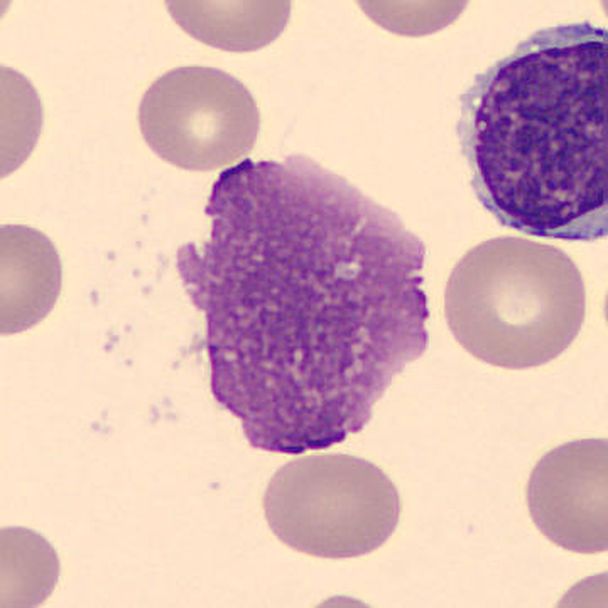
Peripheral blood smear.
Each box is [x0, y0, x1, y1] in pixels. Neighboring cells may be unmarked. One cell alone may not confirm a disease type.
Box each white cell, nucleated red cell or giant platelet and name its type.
Lysed cell: [175, 157, 430, 455]
Lymphocyte: [465, 16, 608, 276]